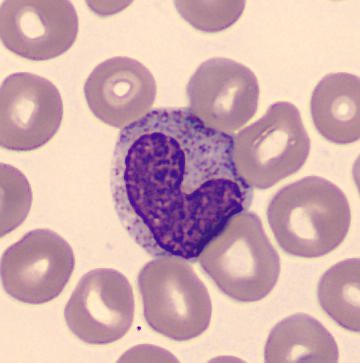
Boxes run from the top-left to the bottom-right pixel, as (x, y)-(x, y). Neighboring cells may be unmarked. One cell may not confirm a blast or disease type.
Blood smear, cell morphology.
Metamyelocyte: (106, 106)-(250, 262)